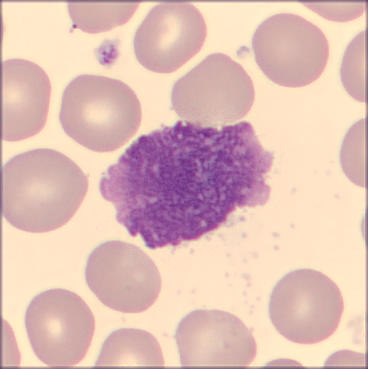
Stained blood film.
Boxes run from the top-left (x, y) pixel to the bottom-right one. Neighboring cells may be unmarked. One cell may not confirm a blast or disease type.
Lysed cell: (100, 118) to (272, 249)